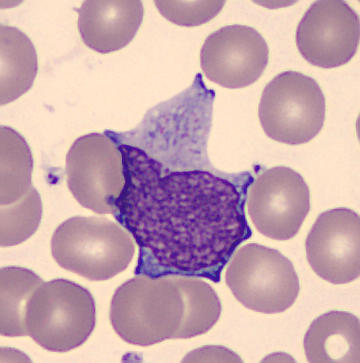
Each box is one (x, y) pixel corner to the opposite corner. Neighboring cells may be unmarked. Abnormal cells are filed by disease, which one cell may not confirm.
Peripheral blood smear.
Hyperbasophilic/activated lymphocyte: (104, 72) to (249, 284)